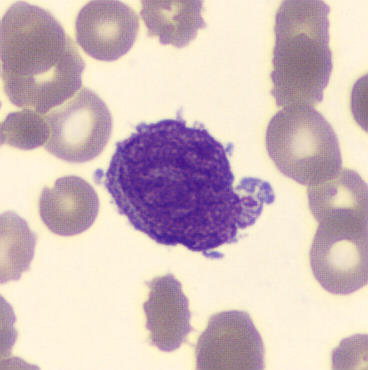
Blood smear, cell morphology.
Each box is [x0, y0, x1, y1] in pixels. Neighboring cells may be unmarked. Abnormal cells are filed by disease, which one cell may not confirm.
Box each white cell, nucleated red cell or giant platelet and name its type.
Acute promyelocytic leukemia (AML-M3) cell: [102, 114, 260, 257]